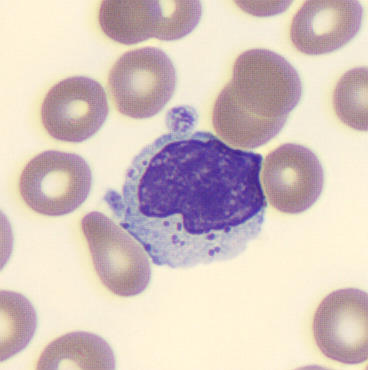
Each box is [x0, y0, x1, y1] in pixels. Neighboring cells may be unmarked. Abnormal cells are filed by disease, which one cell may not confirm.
Microscope photo of a blood film.
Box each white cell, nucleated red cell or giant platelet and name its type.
Large granular lymphocyte: [115, 106, 273, 271]